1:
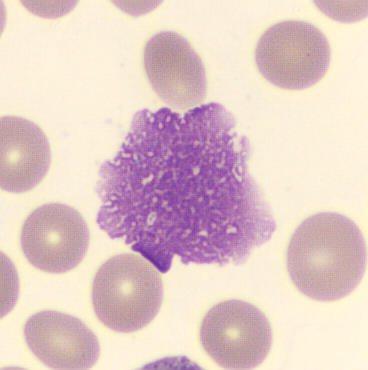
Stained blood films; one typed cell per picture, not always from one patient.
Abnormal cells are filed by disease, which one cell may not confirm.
Lysed cell.
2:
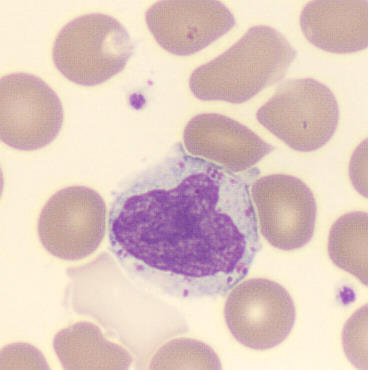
Large granular lymphocyte.
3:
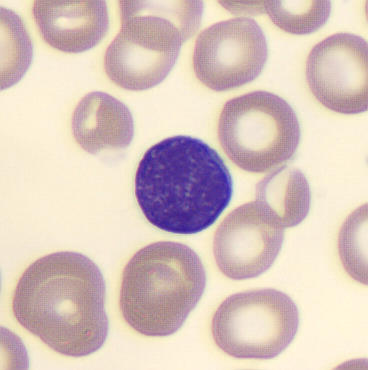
Lymphoblast.
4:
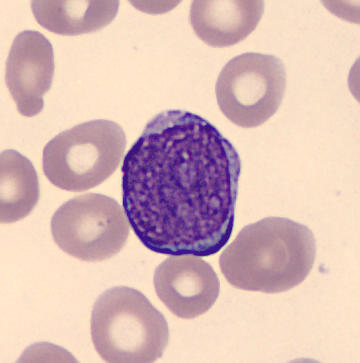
Lymphoblast.
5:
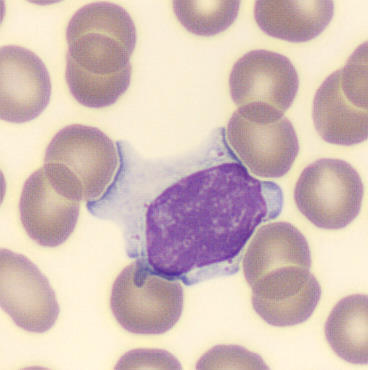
Large granular lymphocyte.
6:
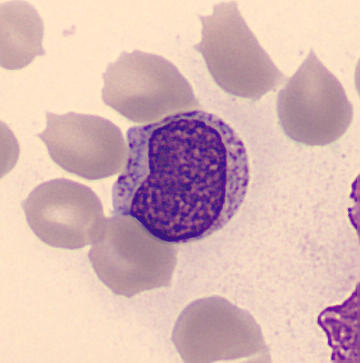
Myelocyte.